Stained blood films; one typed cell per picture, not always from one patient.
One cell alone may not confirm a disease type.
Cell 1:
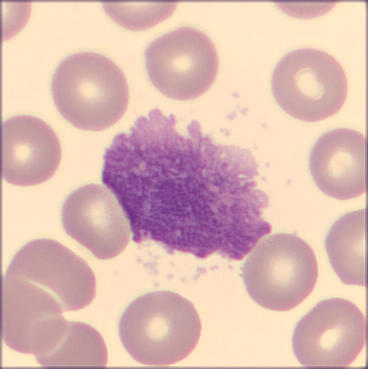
Lysed cell.
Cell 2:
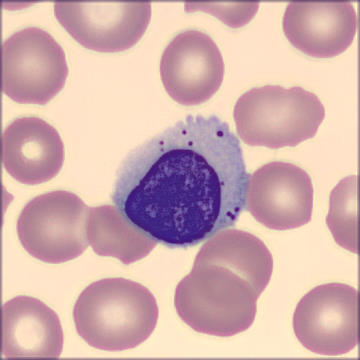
Large granular lymphocyte.
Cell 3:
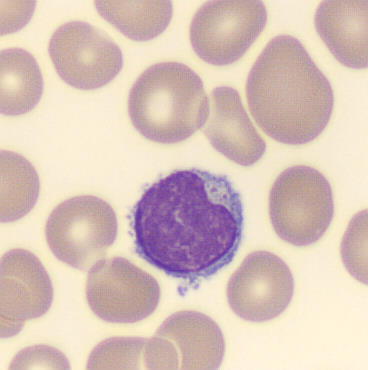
Large granular lymphocyte.
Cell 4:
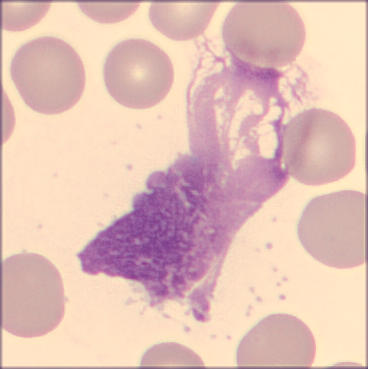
Lysed cell.